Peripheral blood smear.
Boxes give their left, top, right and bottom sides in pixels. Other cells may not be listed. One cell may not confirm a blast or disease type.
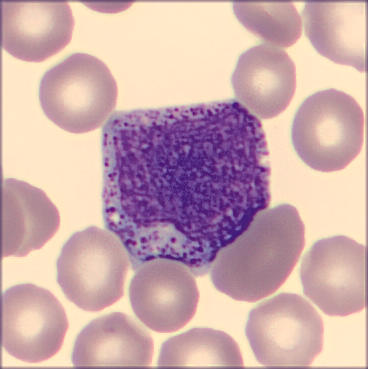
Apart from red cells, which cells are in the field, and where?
Myelocyte: left=97, top=98, right=273, bottom=277